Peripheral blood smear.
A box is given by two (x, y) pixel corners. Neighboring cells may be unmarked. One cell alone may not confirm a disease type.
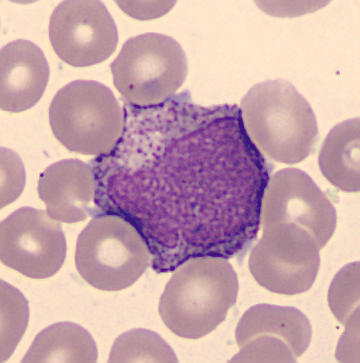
(89, 85)-(268, 277): promyelocyte